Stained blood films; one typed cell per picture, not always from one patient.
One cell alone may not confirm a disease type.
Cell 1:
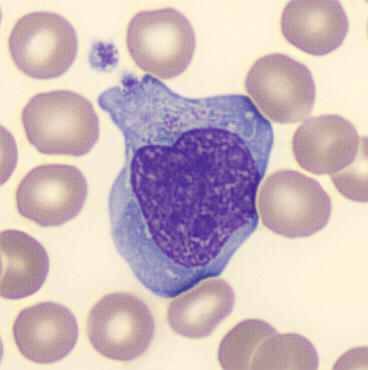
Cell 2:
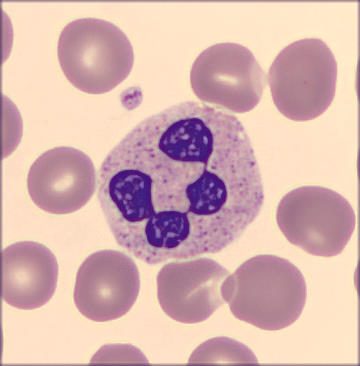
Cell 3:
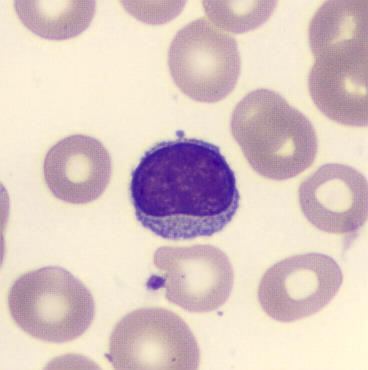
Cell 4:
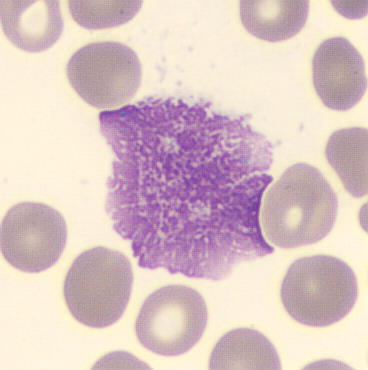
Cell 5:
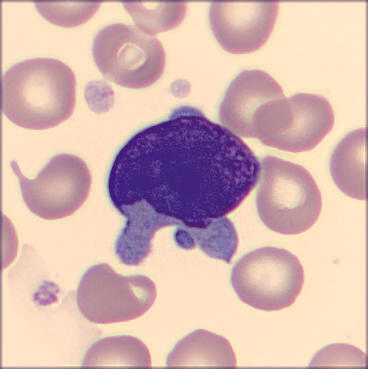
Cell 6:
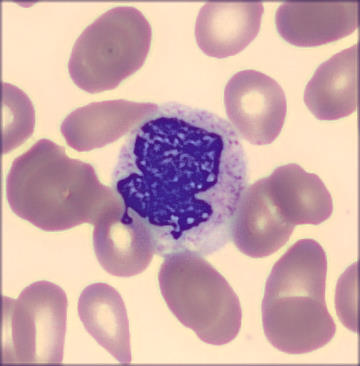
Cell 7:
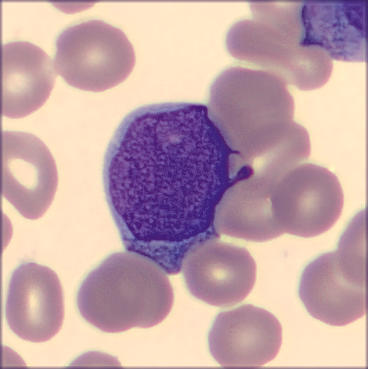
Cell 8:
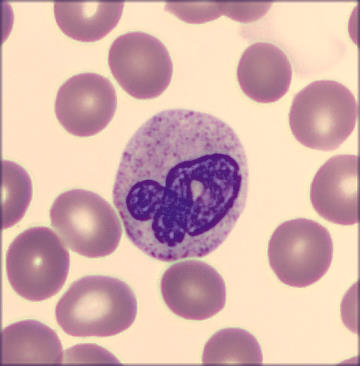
Cell 1: hyperbasophilic/activated lymphocyte
Cell 2: neutrophil
Cell 3: lymphocyte
Cell 4: lysed cell
Cell 5: Sézary cell
Cell 6: neutrophil
Cell 7: myeloblast
Cell 8: neutrophil